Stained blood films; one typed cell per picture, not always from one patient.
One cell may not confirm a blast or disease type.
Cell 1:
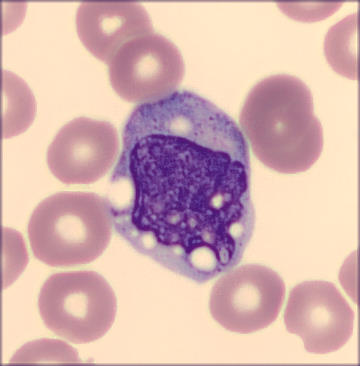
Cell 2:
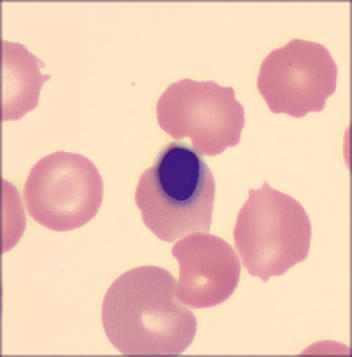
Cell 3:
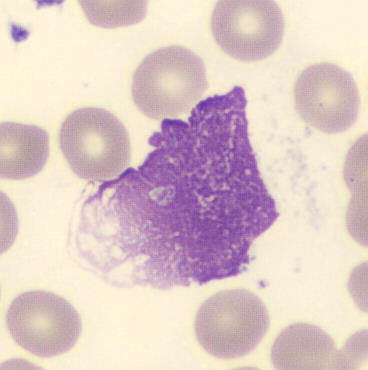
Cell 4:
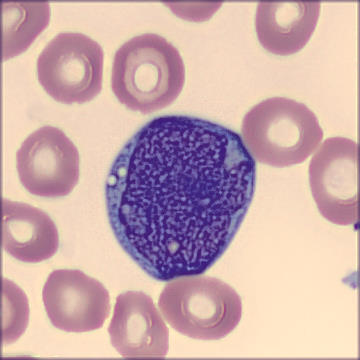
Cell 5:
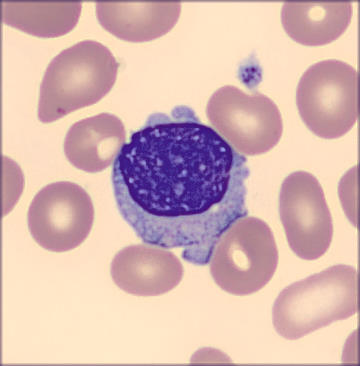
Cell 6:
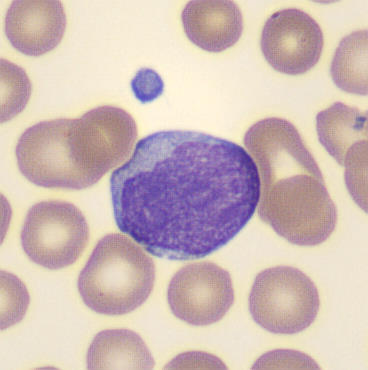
Cell 1: monocyte
Cell 2: erythroblast
Cell 3: lysed cell
Cell 4: undifferentiated blast
Cell 5: hyperbasophilic/activated lymphocyte
Cell 6: undifferentiated blast